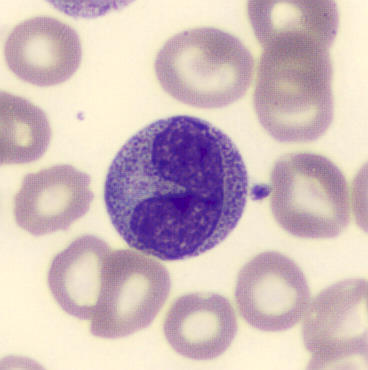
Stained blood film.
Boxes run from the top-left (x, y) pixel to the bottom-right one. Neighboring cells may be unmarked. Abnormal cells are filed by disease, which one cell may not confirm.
Metamyelocyte: (20, 0) to (158, 20)
Metamyelocyte: (99, 113) to (250, 264)